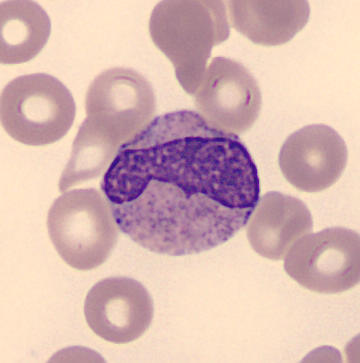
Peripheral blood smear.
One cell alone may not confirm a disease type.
Metamyelocyte.